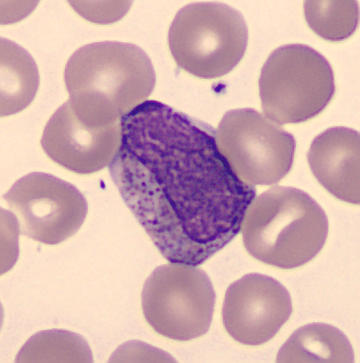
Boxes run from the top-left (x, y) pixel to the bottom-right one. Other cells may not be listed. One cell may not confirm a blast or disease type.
Blood smear, cell morphology.
(108, 101) to (253, 265): myelocyte